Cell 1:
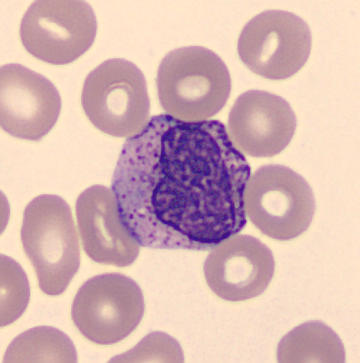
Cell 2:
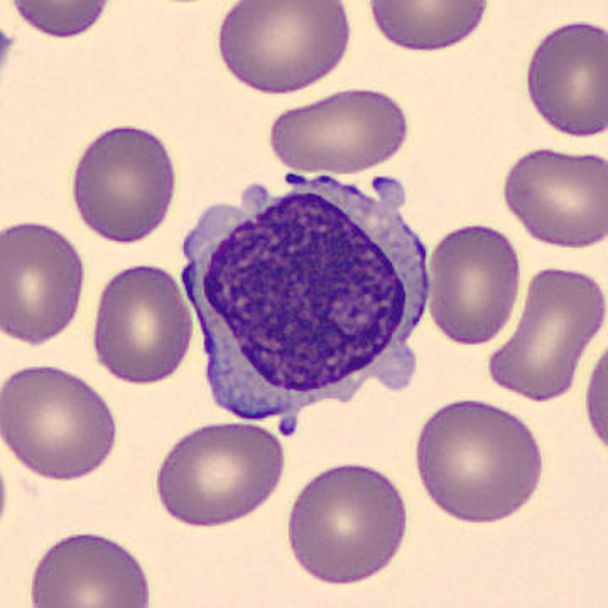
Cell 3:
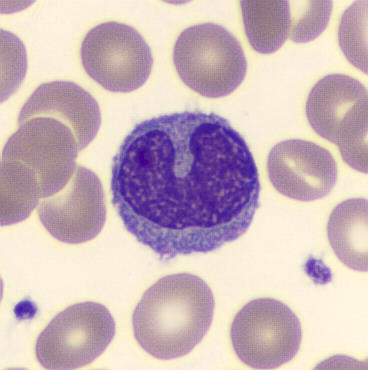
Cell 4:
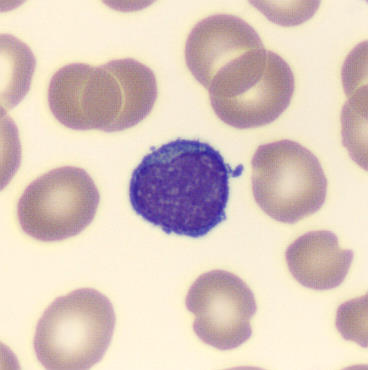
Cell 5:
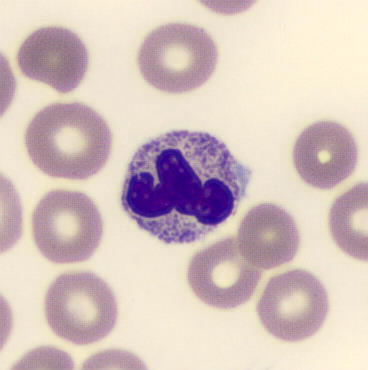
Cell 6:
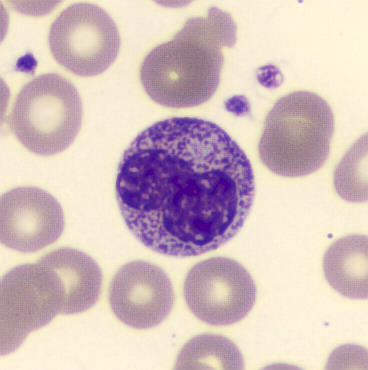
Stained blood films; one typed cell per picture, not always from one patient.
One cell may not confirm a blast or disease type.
Cell 1: myelocyte
Cell 2: marginal zone lymphoma cell
Cell 3: monocyte
Cell 4: hyperbasophilic/activated lymphocyte
Cell 5: neutrophil
Cell 6: metamyelocyte